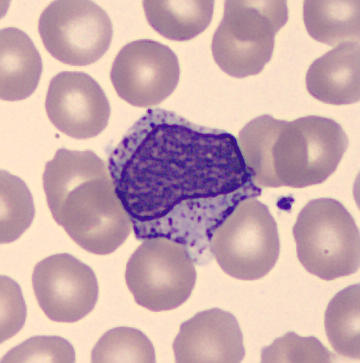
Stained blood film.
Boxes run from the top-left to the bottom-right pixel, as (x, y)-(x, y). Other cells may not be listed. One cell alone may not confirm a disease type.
(105, 107)-(258, 264): myelocyte